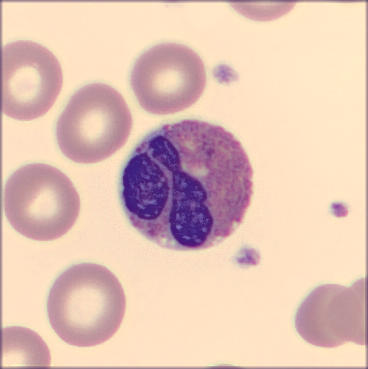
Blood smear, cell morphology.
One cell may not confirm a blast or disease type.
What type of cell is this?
This is an eosinophil.